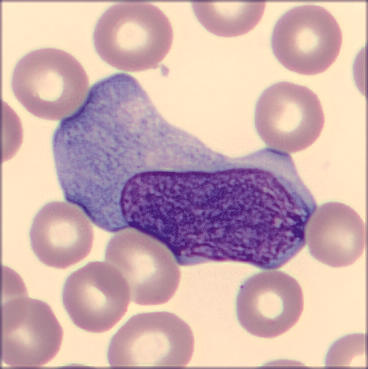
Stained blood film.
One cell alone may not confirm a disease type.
Cell type: hyperbasophilic/activated lymphocyte.